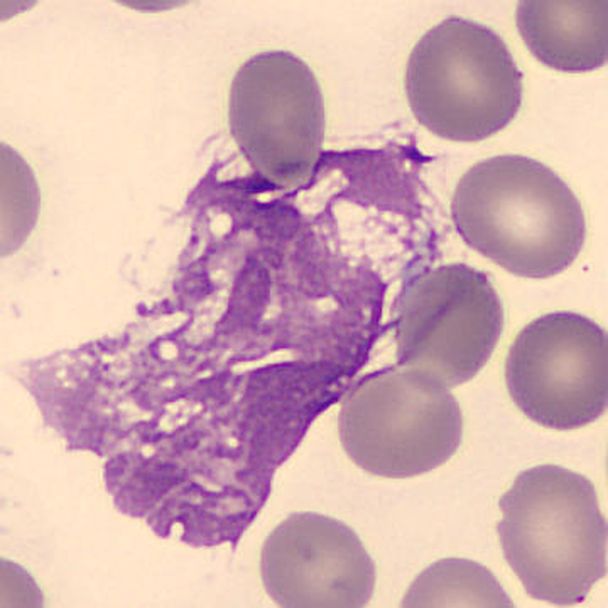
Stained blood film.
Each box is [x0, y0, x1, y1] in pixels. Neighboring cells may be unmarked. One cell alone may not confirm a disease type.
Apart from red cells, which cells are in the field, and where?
Lysed cell: [29, 134, 436, 547]